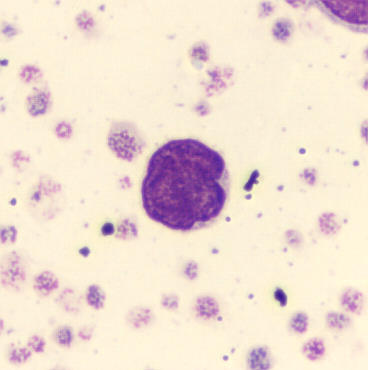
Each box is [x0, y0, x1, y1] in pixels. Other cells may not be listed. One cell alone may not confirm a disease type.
Peripheral blood smear.
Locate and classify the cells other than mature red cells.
Sézary cell: [140, 136, 230, 233]